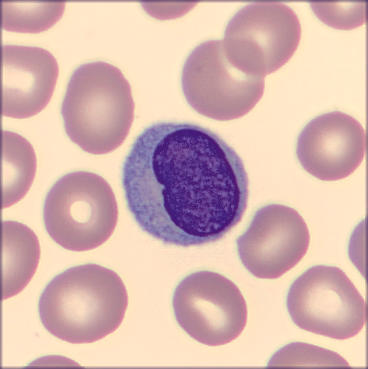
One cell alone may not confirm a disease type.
Blood smear, cell morphology.
Lymphocyte.